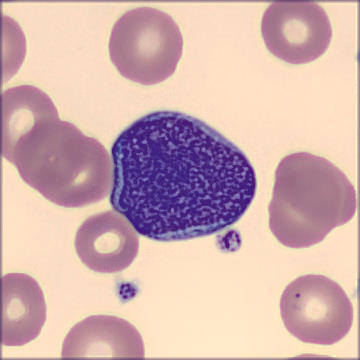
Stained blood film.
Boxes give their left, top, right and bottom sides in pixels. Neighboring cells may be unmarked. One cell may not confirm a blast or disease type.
left=108, top=106, right=257, bottom=242: undifferentiated blast